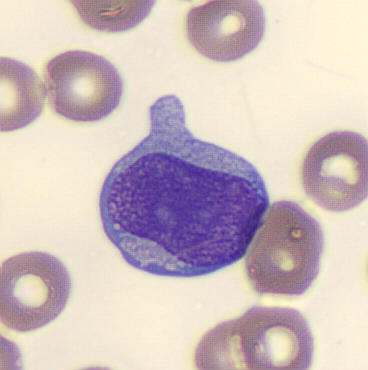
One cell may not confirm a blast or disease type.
Microscope photo of a blood film.
Cell type: myeloblast.